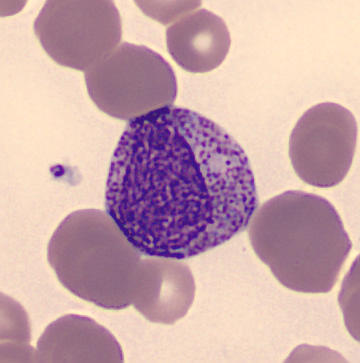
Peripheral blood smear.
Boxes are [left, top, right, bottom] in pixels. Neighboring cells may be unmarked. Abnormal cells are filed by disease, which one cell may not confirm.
Myelocyte: [103, 104, 256, 259]